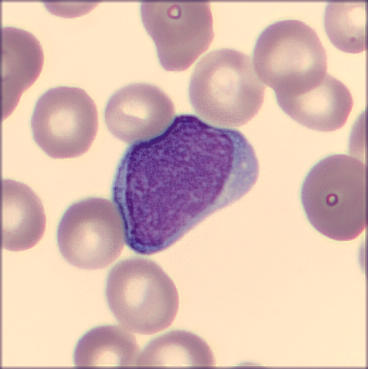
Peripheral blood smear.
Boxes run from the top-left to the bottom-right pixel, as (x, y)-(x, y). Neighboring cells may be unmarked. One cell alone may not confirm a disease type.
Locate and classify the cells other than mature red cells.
Undifferentiated blast: (109, 114)-(260, 257)